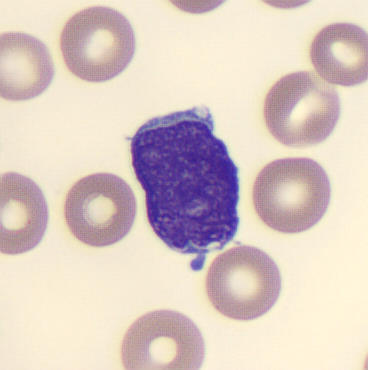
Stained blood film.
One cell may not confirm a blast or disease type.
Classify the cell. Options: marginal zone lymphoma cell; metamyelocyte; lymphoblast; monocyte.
Lymphoblast.